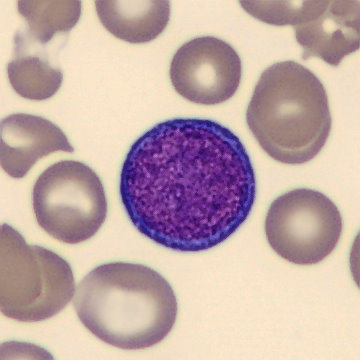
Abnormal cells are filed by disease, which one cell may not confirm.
Microscope photo of a blood film.
The cell is an undifferentiated blast.